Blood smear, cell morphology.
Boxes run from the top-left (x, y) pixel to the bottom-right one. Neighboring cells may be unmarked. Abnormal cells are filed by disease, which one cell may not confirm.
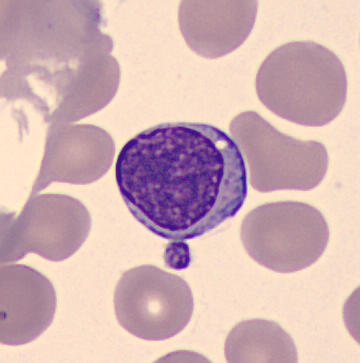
Chronic lymphocytic leukemia cell: (115, 119) to (246, 242)